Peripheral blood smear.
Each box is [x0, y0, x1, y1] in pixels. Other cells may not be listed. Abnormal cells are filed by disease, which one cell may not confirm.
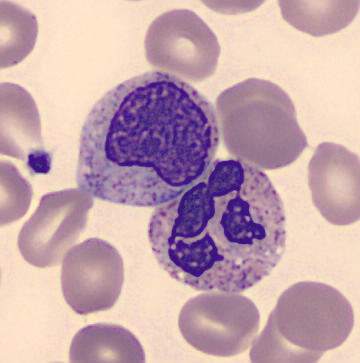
Myelocyte: [75, 67, 219, 210]